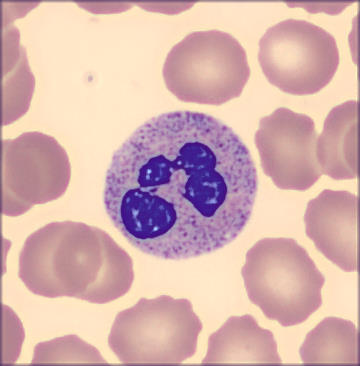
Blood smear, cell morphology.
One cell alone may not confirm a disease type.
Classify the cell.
Neutrophil.